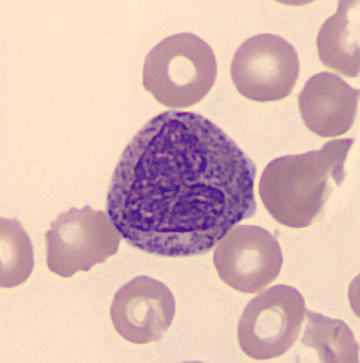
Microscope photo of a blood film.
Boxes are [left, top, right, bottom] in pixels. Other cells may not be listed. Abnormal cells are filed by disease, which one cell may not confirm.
Metamyelocyte: [104, 108, 256, 259]